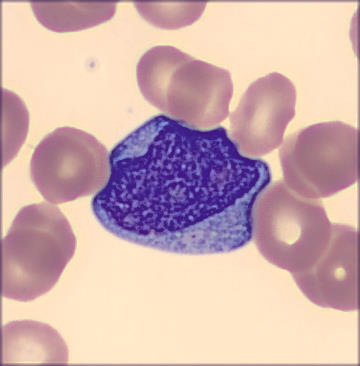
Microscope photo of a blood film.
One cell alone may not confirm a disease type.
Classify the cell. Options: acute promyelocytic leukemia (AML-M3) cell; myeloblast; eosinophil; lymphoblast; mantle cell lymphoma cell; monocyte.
Myeloblast.